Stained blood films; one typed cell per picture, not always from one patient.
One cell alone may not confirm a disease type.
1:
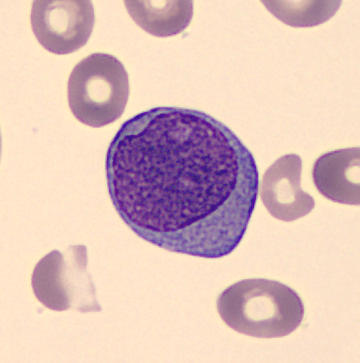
Myeloblast.
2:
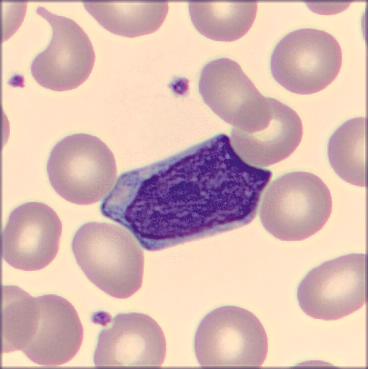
Chronic lymphocytic leukemia cell.
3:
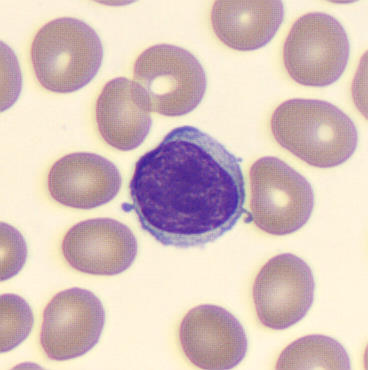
Chronic lymphocytic leukemia cell.
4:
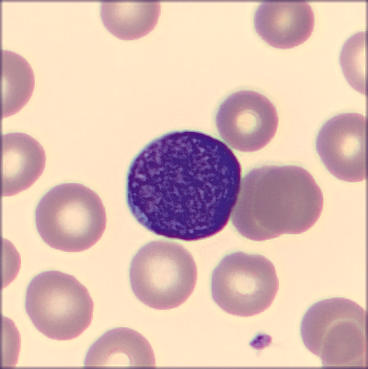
Lymphoblast.